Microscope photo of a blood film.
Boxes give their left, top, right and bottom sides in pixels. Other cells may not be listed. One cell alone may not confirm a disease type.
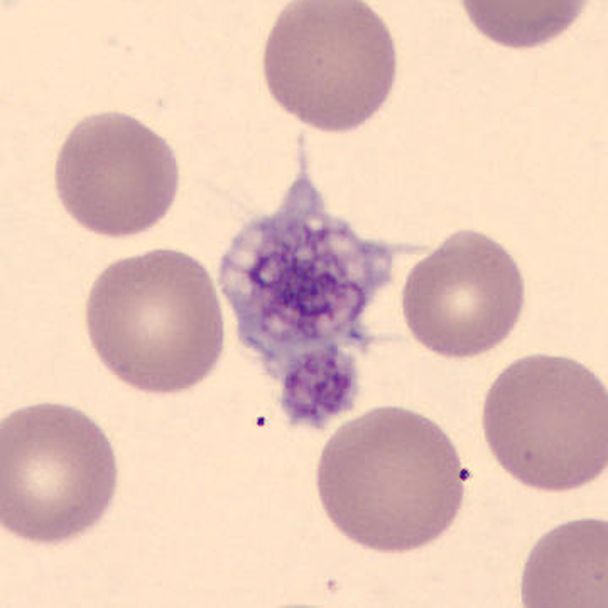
Giant platelet: left=217, top=180, right=392, bottom=433